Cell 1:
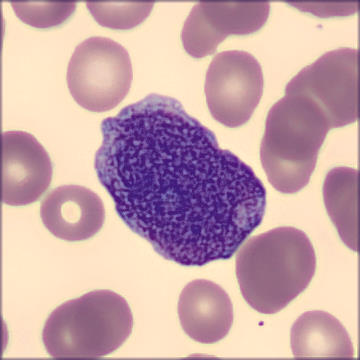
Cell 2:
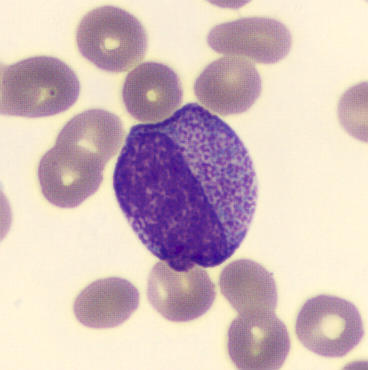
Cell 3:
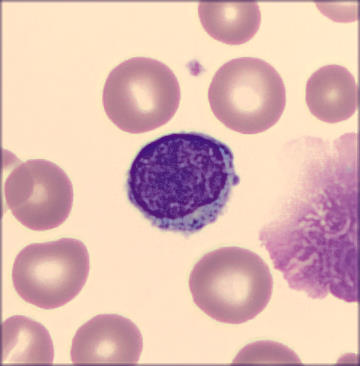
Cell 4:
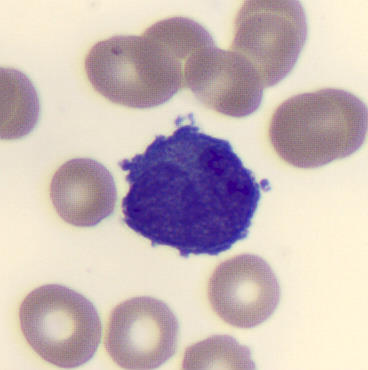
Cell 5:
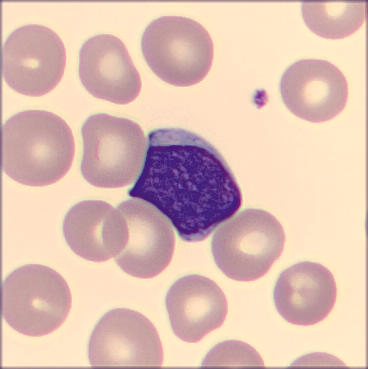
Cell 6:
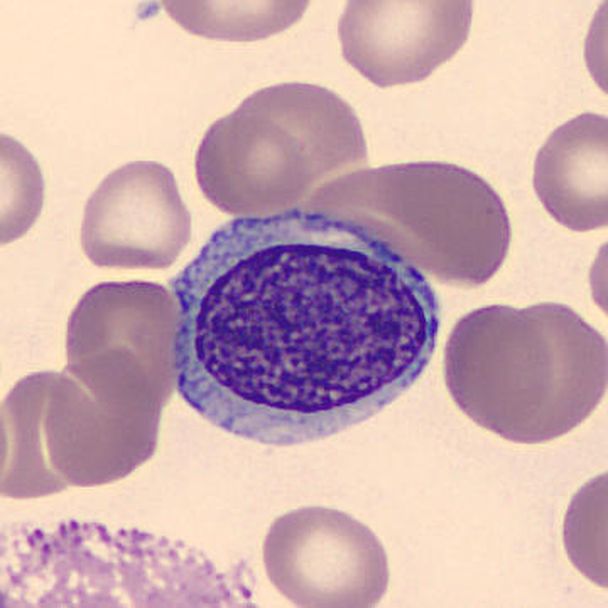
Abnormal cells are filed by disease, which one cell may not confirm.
Cells from blood smears; they may come from different patients.
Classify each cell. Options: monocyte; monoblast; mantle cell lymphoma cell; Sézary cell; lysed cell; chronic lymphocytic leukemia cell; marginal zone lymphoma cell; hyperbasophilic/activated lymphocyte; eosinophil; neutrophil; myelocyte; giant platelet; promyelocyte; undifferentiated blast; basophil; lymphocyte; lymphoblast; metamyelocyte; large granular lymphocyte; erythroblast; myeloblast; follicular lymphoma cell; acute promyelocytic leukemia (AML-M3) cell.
Cell 1: acute promyelocytic leukemia (AML-M3) cell
Cell 2: myelocyte
Cell 3: chronic lymphocytic leukemia cell
Cell 4: acute promyelocytic leukemia (AML-M3) cell
Cell 5: chronic lymphocytic leukemia cell
Cell 6: monoblast